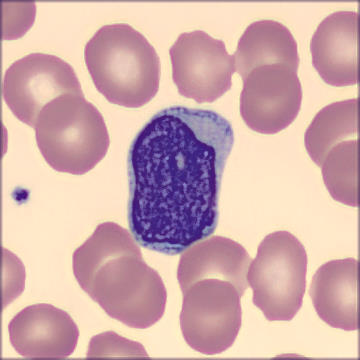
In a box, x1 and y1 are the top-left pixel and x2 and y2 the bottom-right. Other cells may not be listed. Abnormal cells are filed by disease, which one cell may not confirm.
Stained blood film.
x1=125 y1=103 x2=235 y2=254: chronic lymphocytic leukemia cell